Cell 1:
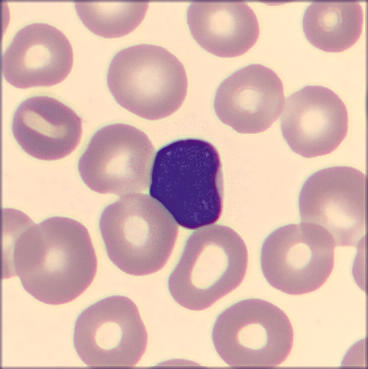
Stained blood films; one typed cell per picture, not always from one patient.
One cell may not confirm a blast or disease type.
Follicular lymphoma cell.
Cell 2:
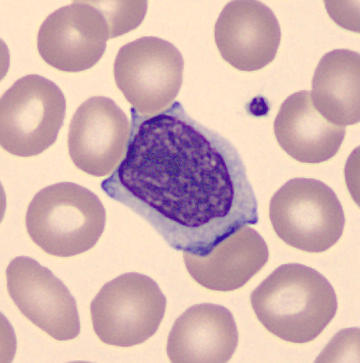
Chronic lymphocytic leukemia cell.
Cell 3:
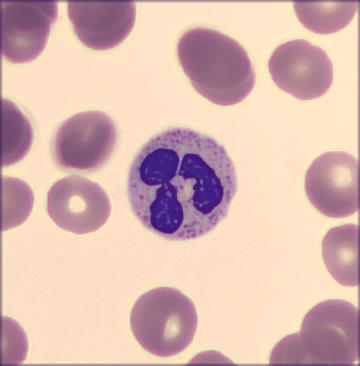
Neutrophil.